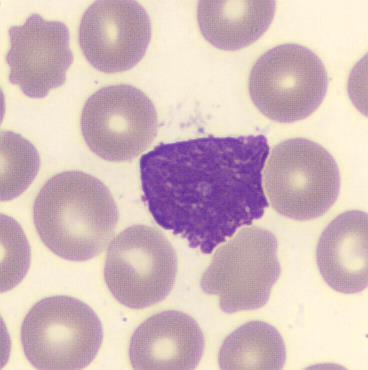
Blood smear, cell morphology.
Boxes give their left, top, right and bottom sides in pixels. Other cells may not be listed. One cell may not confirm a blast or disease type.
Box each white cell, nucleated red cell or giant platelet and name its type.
Lysed cell: left=139, top=132, right=270, bottom=252